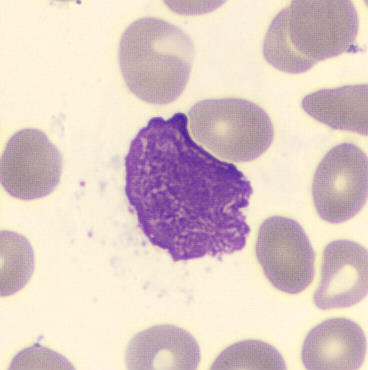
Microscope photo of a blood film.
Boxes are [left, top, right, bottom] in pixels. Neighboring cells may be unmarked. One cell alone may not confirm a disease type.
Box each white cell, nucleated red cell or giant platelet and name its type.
Lysed cell: [122, 110, 255, 265]